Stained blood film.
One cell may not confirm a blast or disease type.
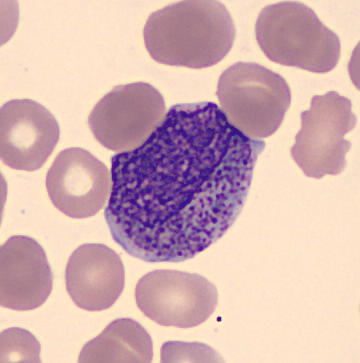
The cell is a myelocyte.